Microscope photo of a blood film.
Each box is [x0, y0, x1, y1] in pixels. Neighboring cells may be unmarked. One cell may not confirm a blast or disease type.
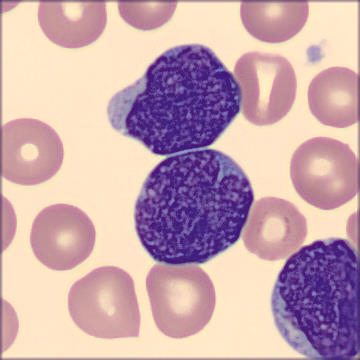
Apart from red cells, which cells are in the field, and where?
3 cells are marked: undifferentiated blast (3).
Undifferentiated blast: [107, 41, 243, 158]
Undifferentiated blast: [133, 148, 255, 267]
Undifferentiated blast: [266, 216, 360, 360]